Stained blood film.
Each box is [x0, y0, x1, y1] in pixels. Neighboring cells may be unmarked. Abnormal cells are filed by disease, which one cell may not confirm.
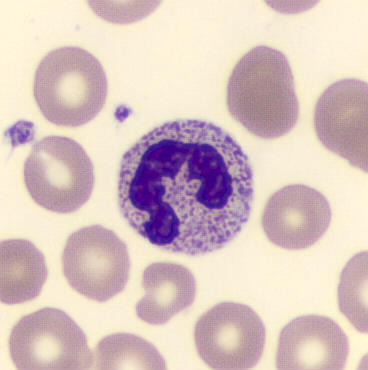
Neutrophil: [114, 116, 258, 260]